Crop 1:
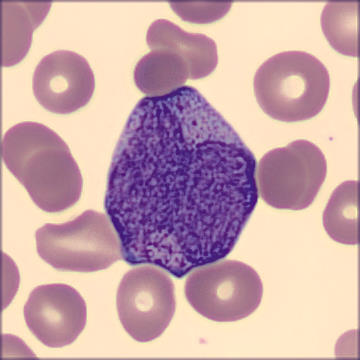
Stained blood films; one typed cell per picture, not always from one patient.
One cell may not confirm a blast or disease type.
Acute promyelocytic leukemia (AML-M3) cell.
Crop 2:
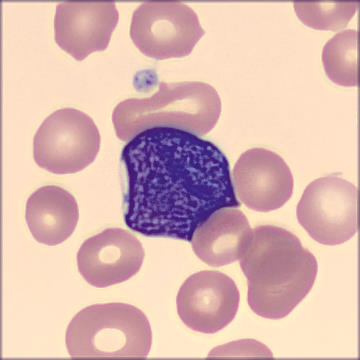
Lymphoblast.
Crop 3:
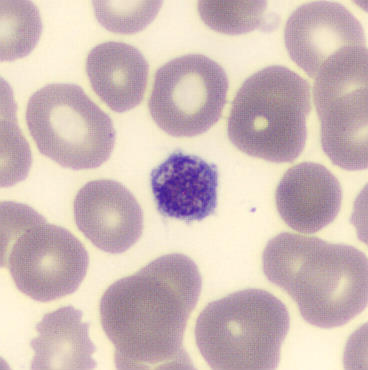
Giant platelet.
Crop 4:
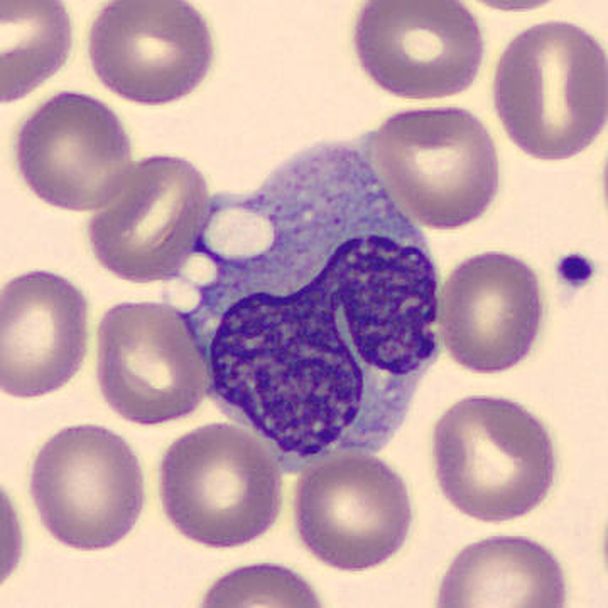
Monocyte.